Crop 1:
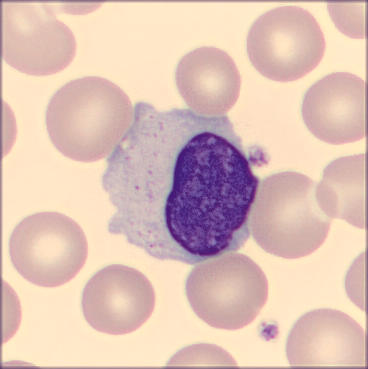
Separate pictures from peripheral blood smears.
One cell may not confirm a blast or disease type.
Large granular lymphocyte.
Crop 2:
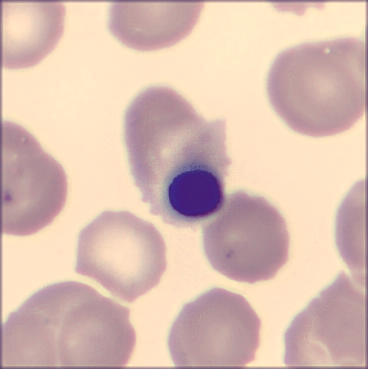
Erythroblast.
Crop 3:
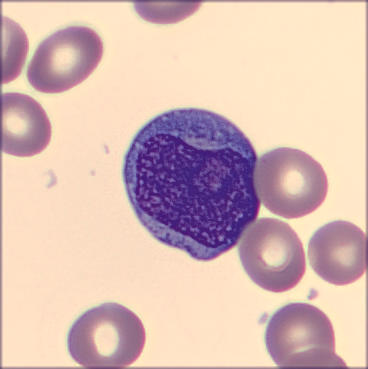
Lymphoblast.